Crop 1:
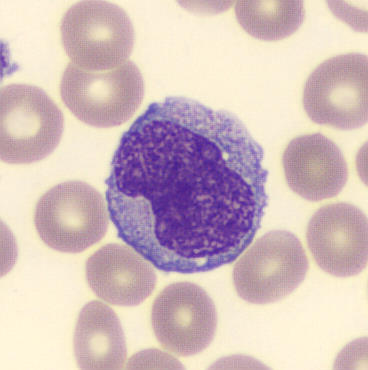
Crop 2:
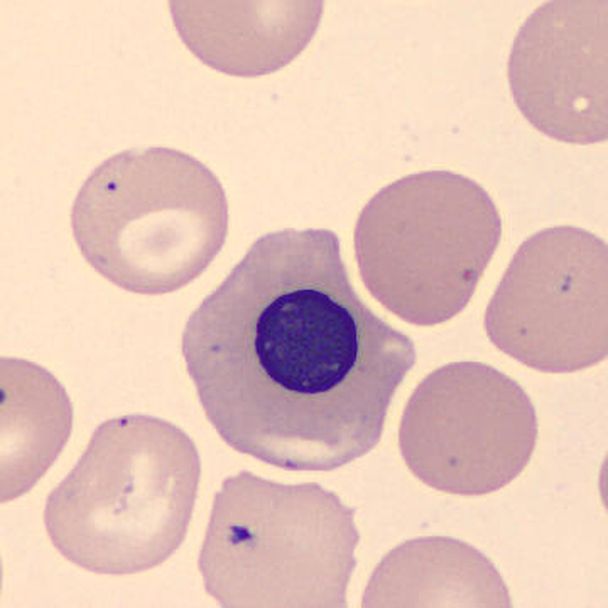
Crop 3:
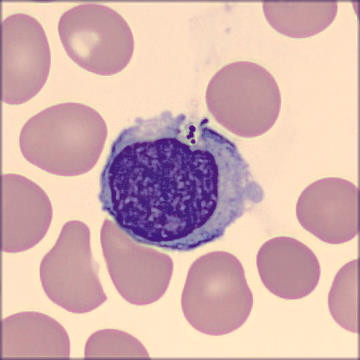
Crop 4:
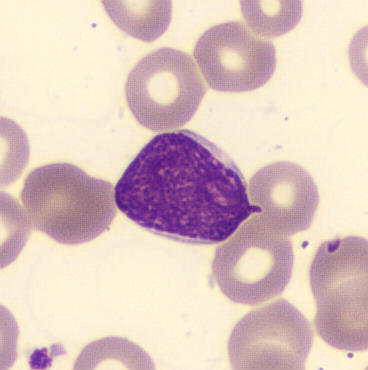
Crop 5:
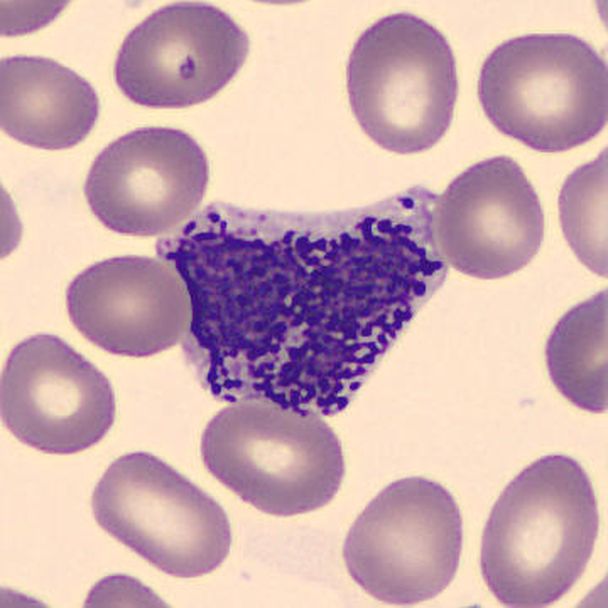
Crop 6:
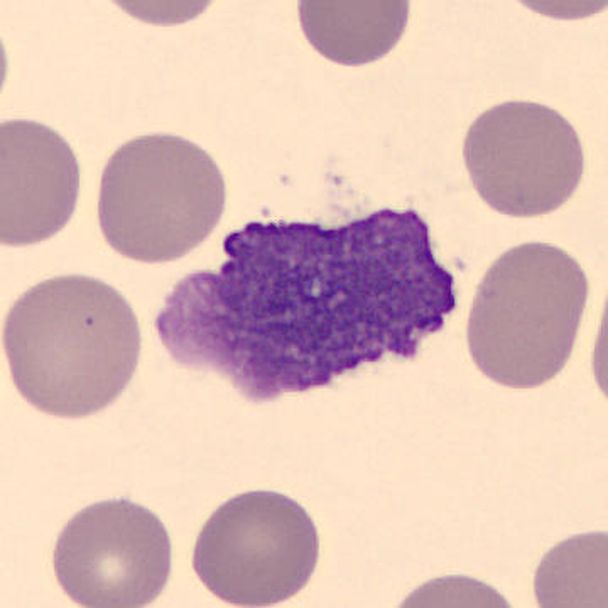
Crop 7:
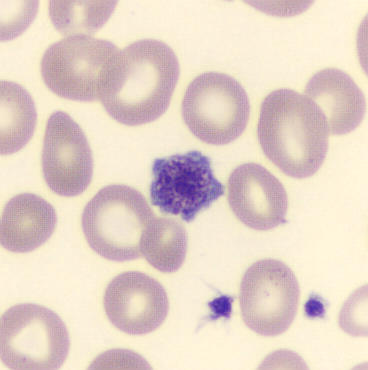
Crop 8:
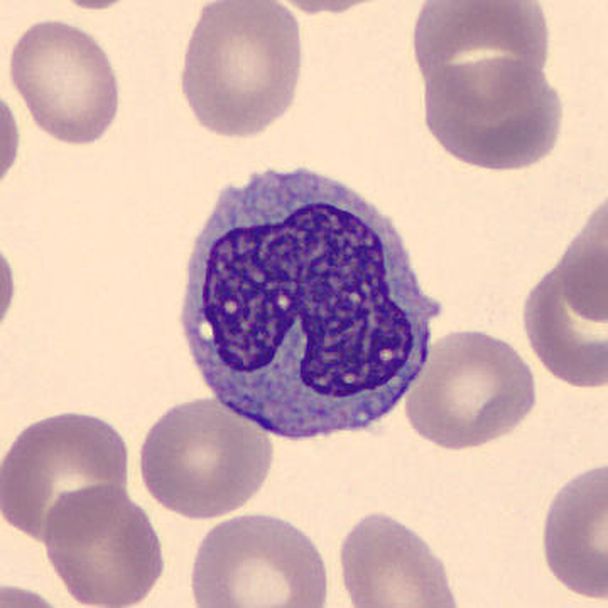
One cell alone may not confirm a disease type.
Cells from blood smears; they may come from different patients.
Crop 1: monocyte
Crop 2: erythroblast
Crop 3: large granular lymphocyte
Crop 4: myeloblast
Crop 5: basophil
Crop 6: lysed cell
Crop 7: giant platelet
Crop 8: monocyte